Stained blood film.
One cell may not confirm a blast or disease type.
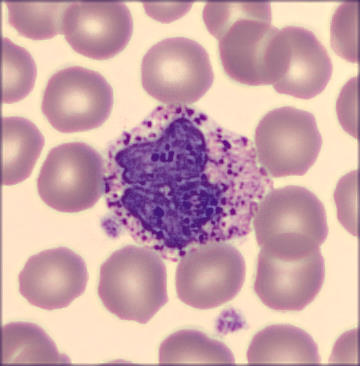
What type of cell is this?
Basophil.